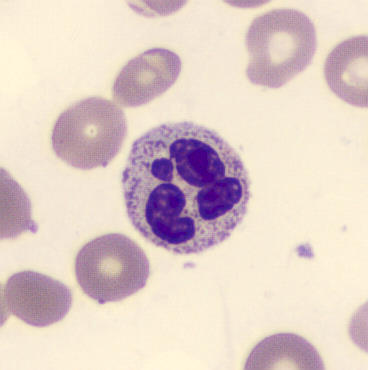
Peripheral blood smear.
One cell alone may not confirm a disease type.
Neutrophil.